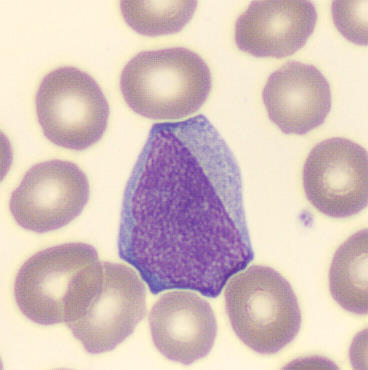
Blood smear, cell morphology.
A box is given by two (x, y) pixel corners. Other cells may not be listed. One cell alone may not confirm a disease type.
Undifferentiated blast: (112, 106)-(258, 301)